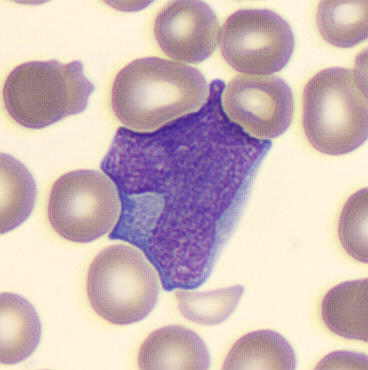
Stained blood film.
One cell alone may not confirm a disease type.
Myeloblast.